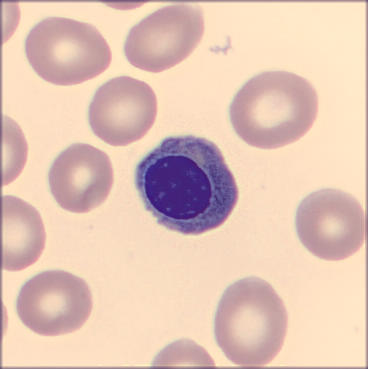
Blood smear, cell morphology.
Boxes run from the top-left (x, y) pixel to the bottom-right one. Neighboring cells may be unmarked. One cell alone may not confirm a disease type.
Erythroblast: (134, 132) to (238, 236)